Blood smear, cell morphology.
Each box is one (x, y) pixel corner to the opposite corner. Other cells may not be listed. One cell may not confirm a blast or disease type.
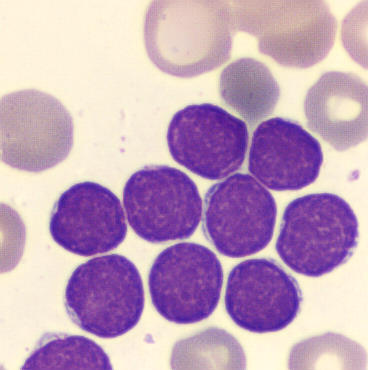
7 cells are marked: follicular lymphoma cell (7).
Follicular lymphoma cell: (39, 255) to (146, 325)
Follicular lymphoma cell: (47, 179) to (129, 257)
Follicular lymphoma cell: (146, 231) to (228, 354)
Follicular lymphoma cell: (163, 101) to (250, 180)
Follicular lymphoma cell: (213, 252) to (310, 313)
Follicular lymphoma cell: (246, 117) to (322, 191)
Follicular lymphoma cell: (271, 172) to (361, 274)